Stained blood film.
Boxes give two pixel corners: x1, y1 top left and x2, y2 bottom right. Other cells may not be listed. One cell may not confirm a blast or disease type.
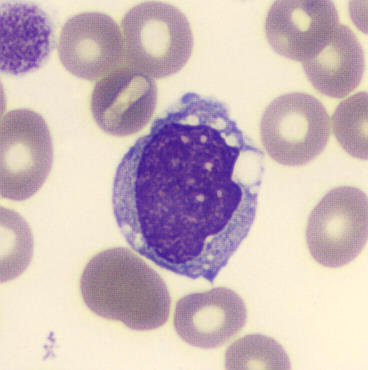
Monocyte: x1=109 y1=90 x2=264 y2=286